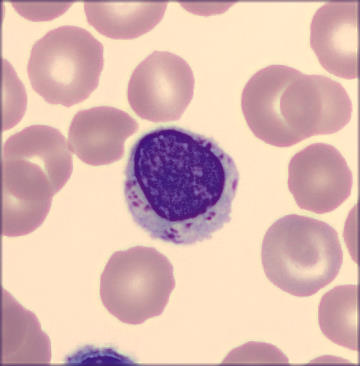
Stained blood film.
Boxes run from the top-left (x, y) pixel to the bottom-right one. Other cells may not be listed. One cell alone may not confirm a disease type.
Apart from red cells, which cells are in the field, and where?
Large granular lymphocyte: (46, 342) to (157, 365)
Large granular lymphocyte: (122, 125) to (239, 246)